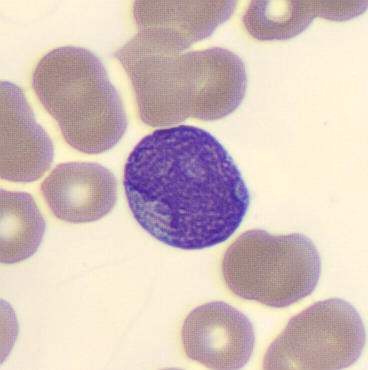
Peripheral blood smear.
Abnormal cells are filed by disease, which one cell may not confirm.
Myeloblast.